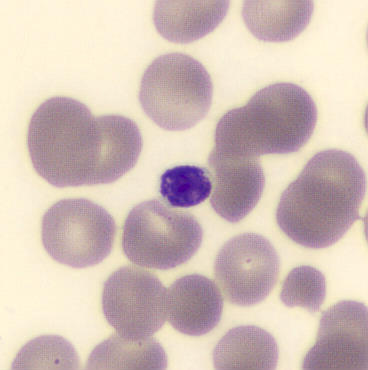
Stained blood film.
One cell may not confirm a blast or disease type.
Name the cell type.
The cell is a giant platelet.